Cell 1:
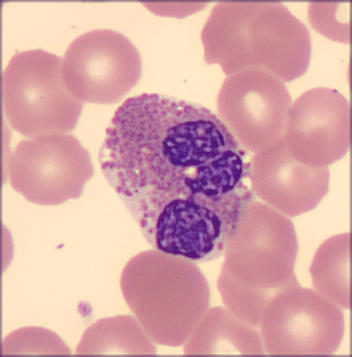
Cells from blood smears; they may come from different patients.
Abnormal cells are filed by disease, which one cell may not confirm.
Eosinophil.
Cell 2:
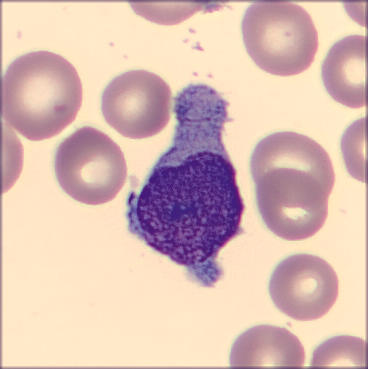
Monocyte.
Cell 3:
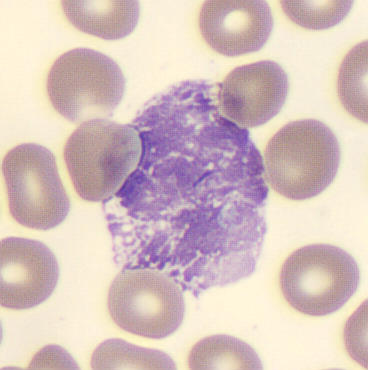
Lysed cell.